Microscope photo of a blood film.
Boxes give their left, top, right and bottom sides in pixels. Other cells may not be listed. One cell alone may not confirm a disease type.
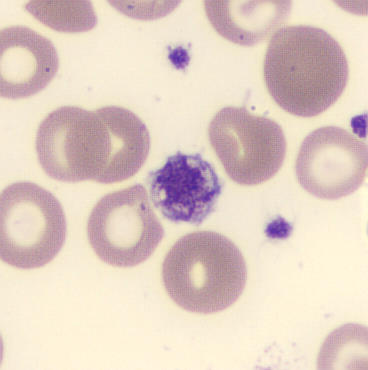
Giant platelet: left=150, top=153, right=221, bottom=225